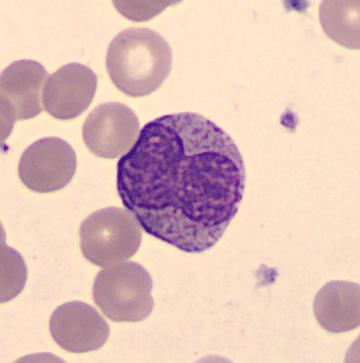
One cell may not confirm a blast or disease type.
Microscope photo of a blood film.
This is a metamyelocyte.